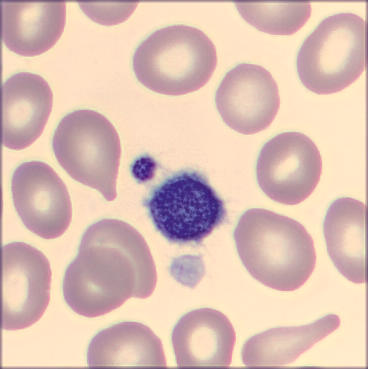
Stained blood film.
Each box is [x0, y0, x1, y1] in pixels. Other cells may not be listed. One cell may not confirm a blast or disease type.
[142, 167, 226, 246]: giant platelet